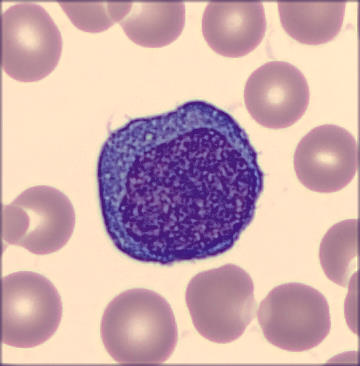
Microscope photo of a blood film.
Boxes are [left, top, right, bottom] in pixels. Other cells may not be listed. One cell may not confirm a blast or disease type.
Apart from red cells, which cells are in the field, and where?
Hyperbasophilic/activated lymphocyte: [93, 97, 263, 268]